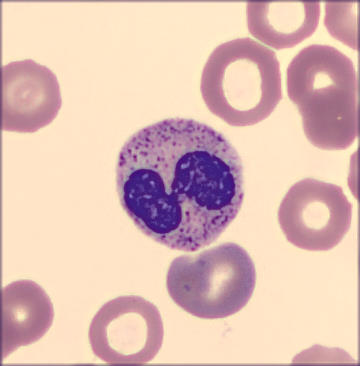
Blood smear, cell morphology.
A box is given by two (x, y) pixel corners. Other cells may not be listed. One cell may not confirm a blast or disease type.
(113, 116)-(246, 254): neutrophil